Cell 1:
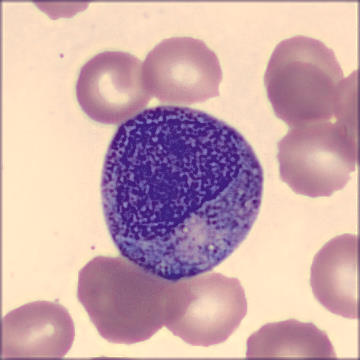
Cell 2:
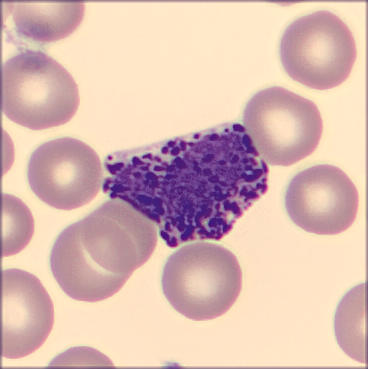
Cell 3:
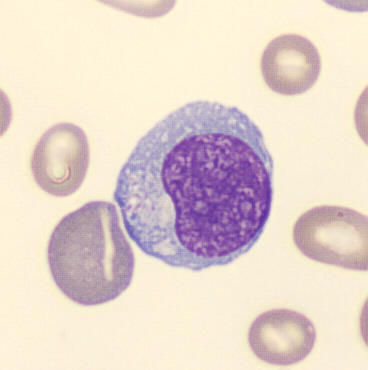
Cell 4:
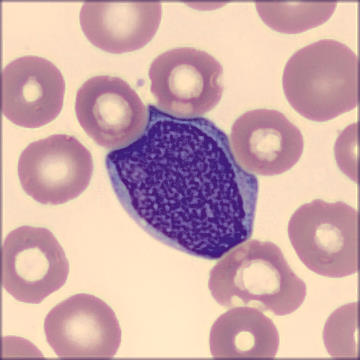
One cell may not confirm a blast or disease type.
Stained blood films; one typed cell per picture, not always from one patient.
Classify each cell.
Cell 1: promyelocyte
Cell 2: basophil
Cell 3: hyperbasophilic/activated lymphocyte
Cell 4: undifferentiated blast